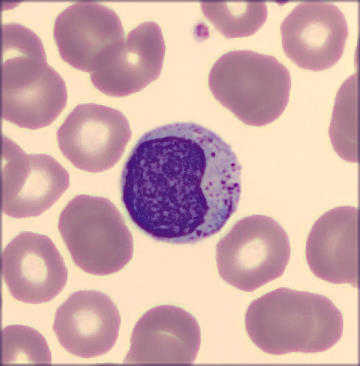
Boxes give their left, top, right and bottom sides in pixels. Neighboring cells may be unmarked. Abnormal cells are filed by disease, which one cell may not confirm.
Peripheral blood smear.
Large granular lymphocyte: left=119, top=120, right=242, bottom=245